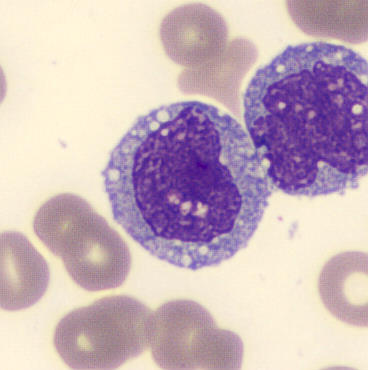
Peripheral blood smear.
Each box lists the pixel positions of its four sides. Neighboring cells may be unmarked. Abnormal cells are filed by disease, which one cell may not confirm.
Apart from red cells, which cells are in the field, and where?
Monocyte: left=100, top=98, right=274, bottom=272
Monocyte: left=242, top=39, right=367, bottom=203